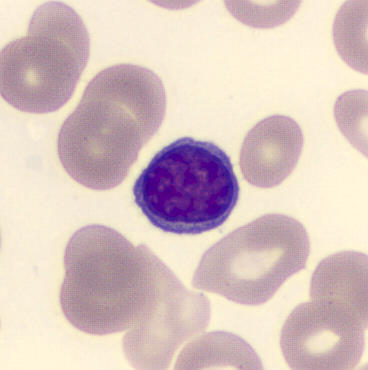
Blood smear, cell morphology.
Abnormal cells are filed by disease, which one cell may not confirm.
Lymphocyte.